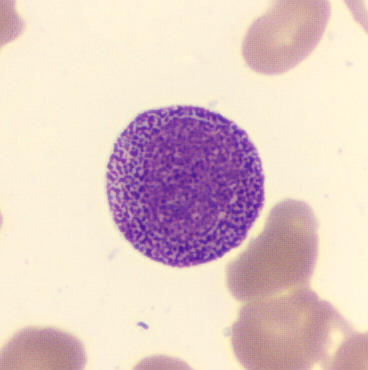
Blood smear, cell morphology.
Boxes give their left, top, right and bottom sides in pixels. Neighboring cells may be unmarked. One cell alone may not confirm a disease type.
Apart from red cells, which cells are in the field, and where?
Acute promyelocytic leukemia (AML-M3) cell: left=101, top=102, right=267, bottom=269